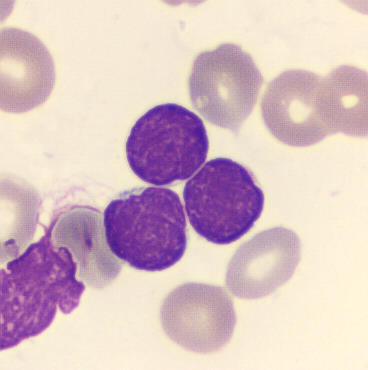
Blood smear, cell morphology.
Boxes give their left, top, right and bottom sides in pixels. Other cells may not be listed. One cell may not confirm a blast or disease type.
3 cells are marked: follicular lymphoma cell (3).
left=100, top=181, right=188, bottom=272: follicular lymphoma cell
left=123, top=99, right=208, bottom=184: follicular lymphoma cell
left=182, top=155, right=266, bottom=244: follicular lymphoma cell